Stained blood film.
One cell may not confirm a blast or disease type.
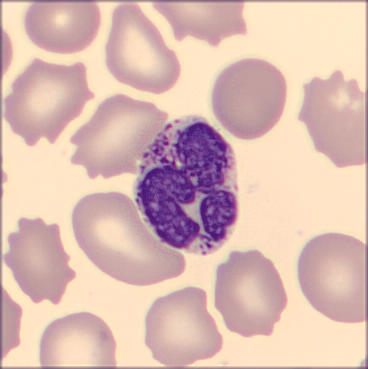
Classified as a basophil.